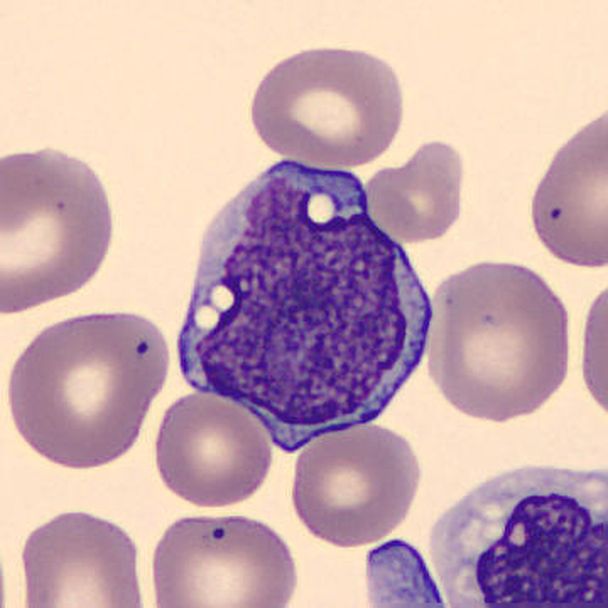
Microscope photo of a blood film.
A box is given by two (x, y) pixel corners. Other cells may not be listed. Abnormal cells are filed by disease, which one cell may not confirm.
Myeloblast: (175, 161)-(432, 455)